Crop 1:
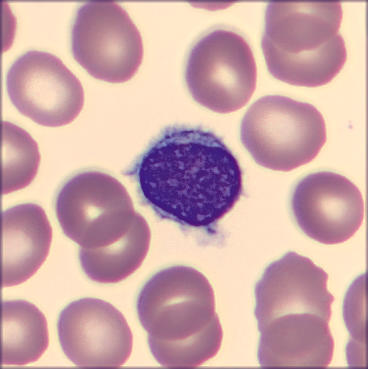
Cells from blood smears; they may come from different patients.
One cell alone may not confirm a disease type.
Lymphocyte.
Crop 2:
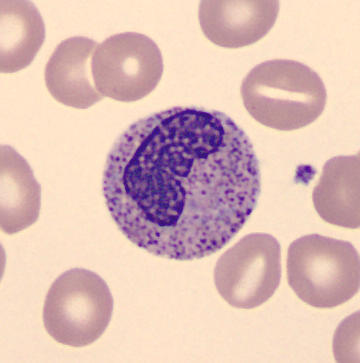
Metamyelocyte.
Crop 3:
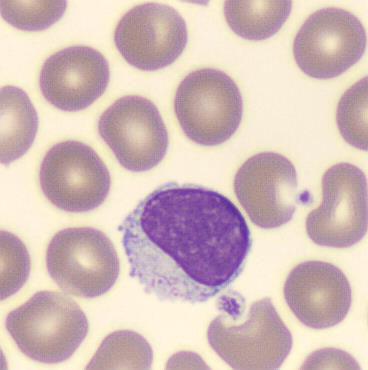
Large granular lymphocyte.